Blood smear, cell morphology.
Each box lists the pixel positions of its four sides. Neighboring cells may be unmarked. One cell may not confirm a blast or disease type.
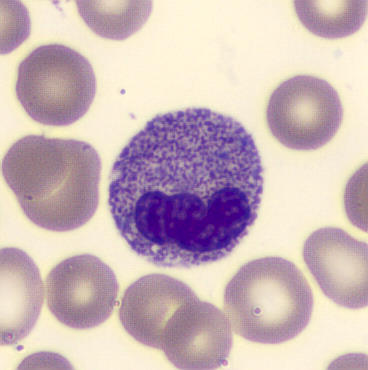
Neutrophil: left=105, top=105, right=268, bottom=270